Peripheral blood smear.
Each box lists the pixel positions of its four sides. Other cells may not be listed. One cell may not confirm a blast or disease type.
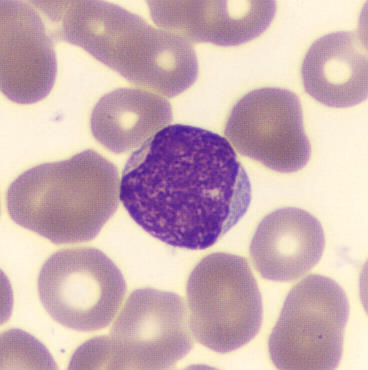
Undifferentiated blast or myeloblast (labeled differently on repeated readings): left=119, top=122, right=253, bottom=252